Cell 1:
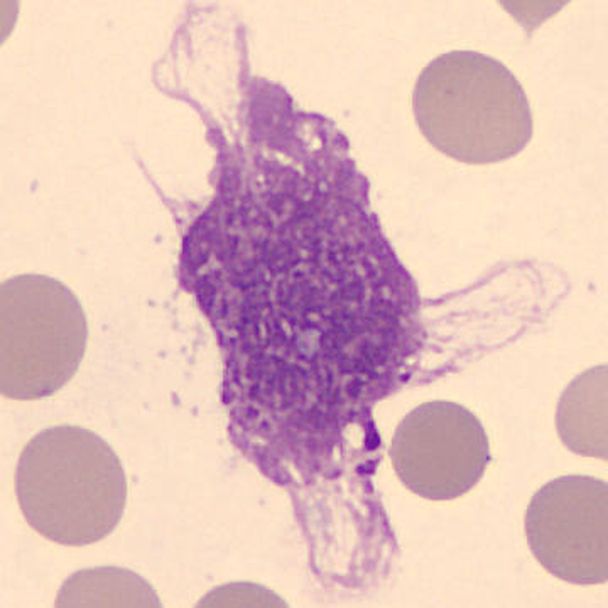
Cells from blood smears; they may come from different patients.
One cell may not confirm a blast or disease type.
Lysed cell.
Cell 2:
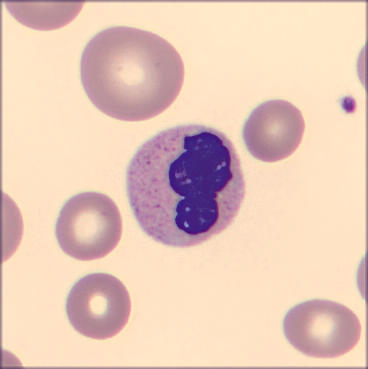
Neutrophil.
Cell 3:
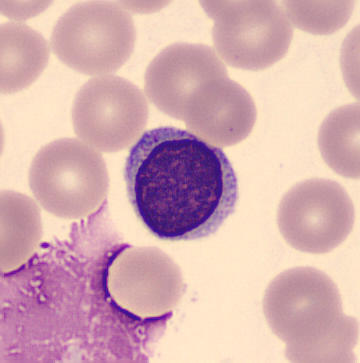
Chronic lymphocytic leukemia cell.